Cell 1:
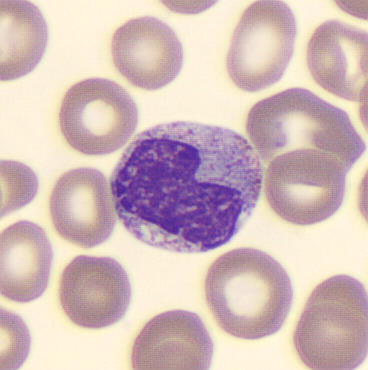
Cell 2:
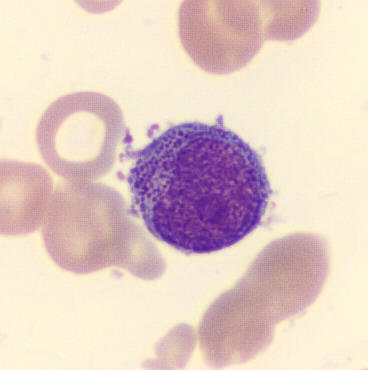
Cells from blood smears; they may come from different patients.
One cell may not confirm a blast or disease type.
Cell 1: metamyelocyte
Cell 2: acute promyelocytic leukemia (AML-M3) cell